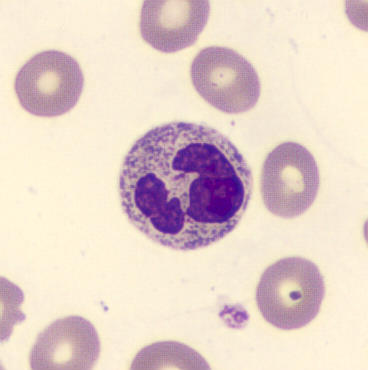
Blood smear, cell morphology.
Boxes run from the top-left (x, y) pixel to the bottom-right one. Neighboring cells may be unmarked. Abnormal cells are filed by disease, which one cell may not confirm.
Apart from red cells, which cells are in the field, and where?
Neutrophil: (116, 118) to (255, 254)